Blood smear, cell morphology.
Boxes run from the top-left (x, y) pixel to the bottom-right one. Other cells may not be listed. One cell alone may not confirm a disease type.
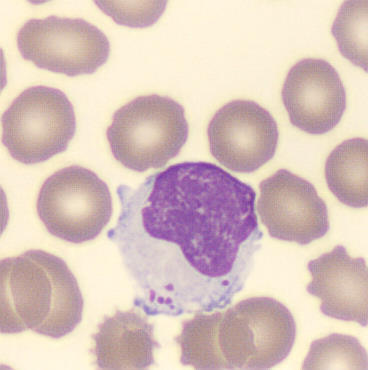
Large granular lymphocyte: (114, 159) to (264, 319)